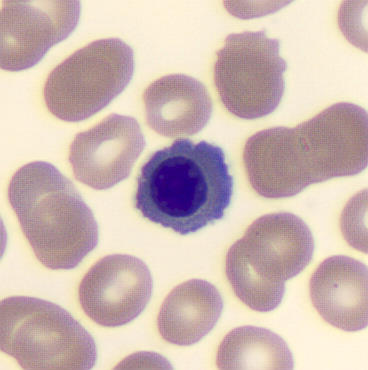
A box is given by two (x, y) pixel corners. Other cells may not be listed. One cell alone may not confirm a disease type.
Blood smear, cell morphology.
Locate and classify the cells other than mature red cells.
Erythroblast: (133, 135)-(236, 237)